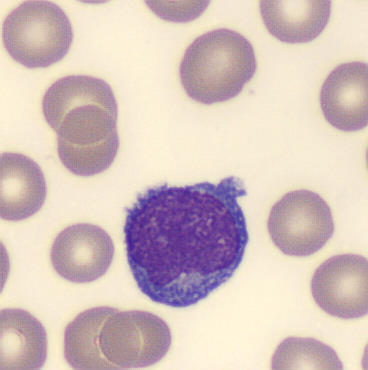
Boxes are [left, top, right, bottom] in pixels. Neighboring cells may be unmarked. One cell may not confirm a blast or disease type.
Microscope photo of a blood film.
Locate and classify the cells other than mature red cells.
Hyperbasophilic/activated lymphocyte: [119, 175, 253, 311]